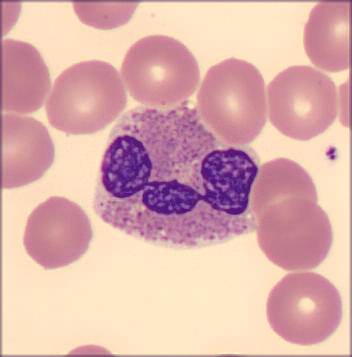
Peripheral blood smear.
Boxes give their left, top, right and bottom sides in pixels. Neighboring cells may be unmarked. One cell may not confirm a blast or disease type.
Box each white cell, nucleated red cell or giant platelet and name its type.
Eosinophil: left=93, top=100, right=258, bottom=250